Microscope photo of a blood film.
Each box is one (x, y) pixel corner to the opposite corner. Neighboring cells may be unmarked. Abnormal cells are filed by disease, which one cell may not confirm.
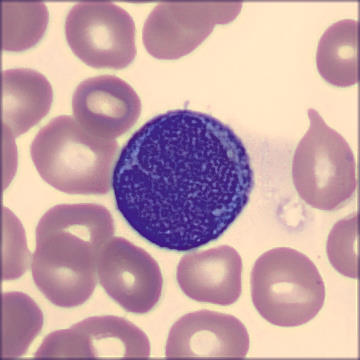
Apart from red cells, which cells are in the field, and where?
Acute promyelocytic leukemia (AML-M3) cell: (110, 107) to (256, 252)